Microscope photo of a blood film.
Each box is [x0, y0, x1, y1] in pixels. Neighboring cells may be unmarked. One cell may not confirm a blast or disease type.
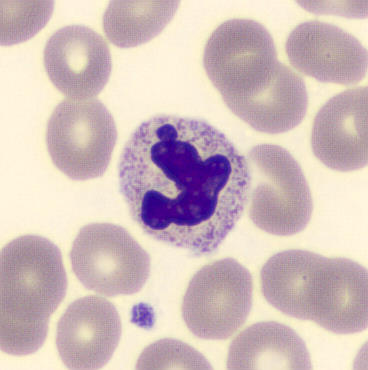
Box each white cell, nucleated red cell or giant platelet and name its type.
Neutrophil: [117, 110, 250, 258]